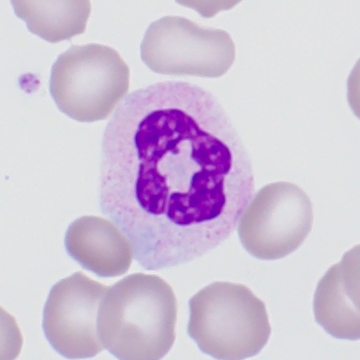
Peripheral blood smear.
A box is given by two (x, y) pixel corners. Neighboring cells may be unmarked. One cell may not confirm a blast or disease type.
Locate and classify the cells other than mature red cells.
Neutrophil: (95, 79)-(259, 272)